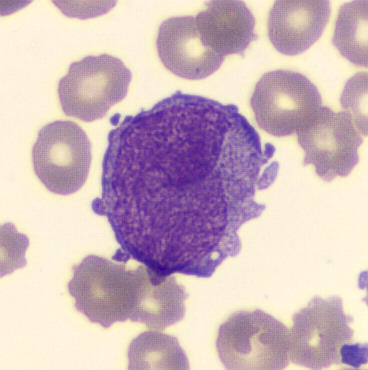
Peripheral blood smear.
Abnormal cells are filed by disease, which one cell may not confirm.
This is an acute promyelocytic leukemia (AML-M3) cell.